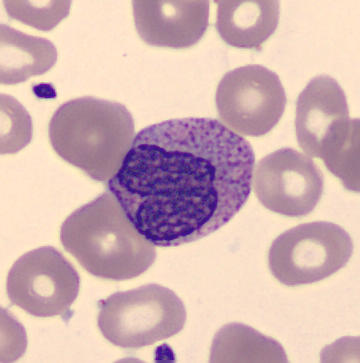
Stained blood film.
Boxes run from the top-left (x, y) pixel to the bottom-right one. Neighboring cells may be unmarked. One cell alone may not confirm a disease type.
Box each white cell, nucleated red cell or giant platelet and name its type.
Metamyelocyte: (107, 114) to (256, 248)